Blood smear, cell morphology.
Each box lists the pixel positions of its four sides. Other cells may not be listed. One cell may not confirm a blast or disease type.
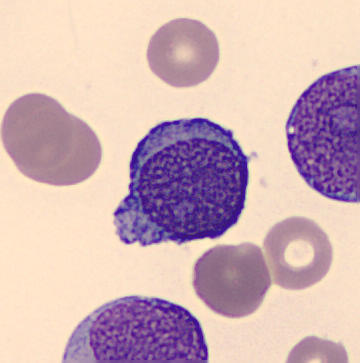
3 cells are marked: myeloblast (3).
Myeloblast: left=70, top=298, right=224, bottom=362
Myeloblast: left=111, top=115, right=252, bottom=248
Myeloblast: left=280, top=61, right=360, bottom=208